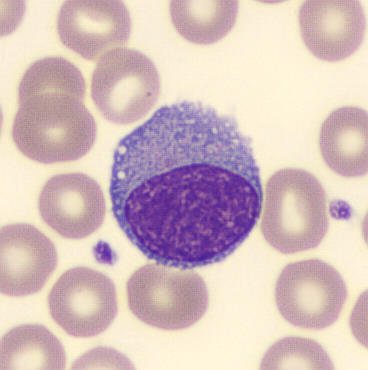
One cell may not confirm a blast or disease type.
Stained blood film.
This is a hyperbasophilic/activated lymphocyte.